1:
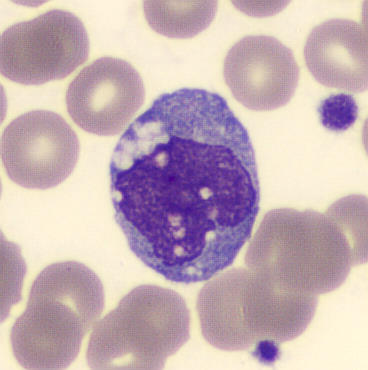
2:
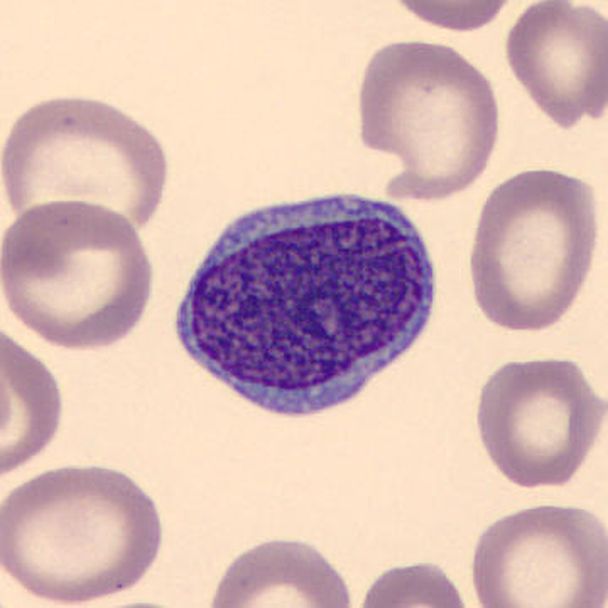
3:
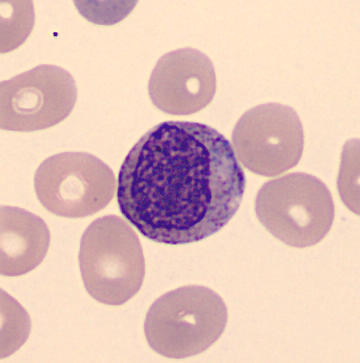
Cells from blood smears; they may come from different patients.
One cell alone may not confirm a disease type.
1: monocyte
2: monoblast
3: myelocyte